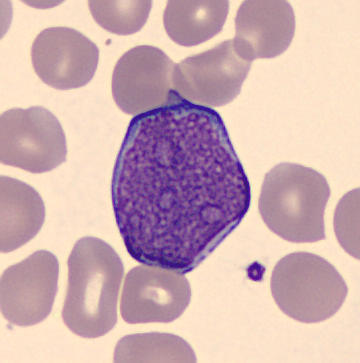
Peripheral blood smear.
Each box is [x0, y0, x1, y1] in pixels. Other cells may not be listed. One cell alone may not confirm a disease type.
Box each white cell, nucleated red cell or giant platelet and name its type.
Lymphoblast: [108, 93, 251, 273]